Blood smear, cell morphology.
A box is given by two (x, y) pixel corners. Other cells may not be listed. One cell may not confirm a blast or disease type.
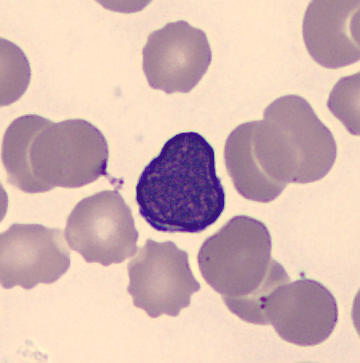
(133, 129)-(225, 235): Sézary cell